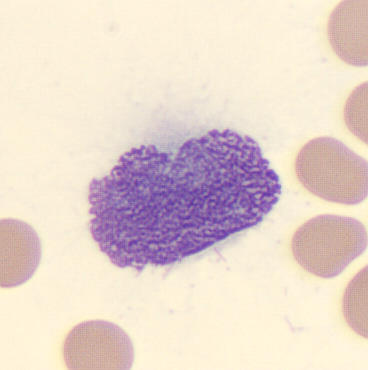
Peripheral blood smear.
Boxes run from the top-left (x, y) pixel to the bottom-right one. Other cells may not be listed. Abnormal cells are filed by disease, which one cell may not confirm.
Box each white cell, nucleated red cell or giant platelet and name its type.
Lysed cell: (85, 112) to (280, 277)